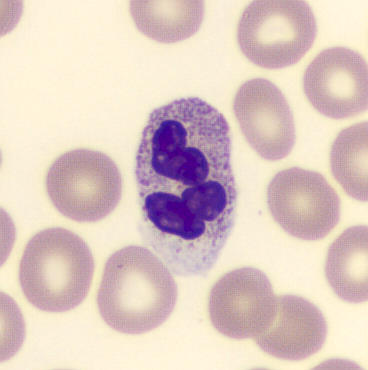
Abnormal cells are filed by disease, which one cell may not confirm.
Stained blood film.
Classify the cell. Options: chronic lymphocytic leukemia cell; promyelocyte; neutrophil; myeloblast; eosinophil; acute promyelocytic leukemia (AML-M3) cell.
The cell is a neutrophil.